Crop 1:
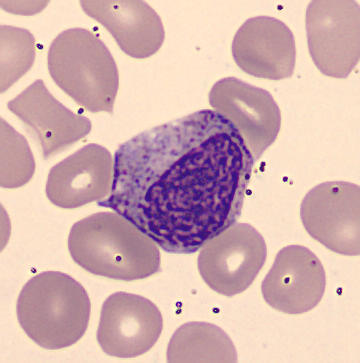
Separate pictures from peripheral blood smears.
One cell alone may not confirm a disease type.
Myelocyte.
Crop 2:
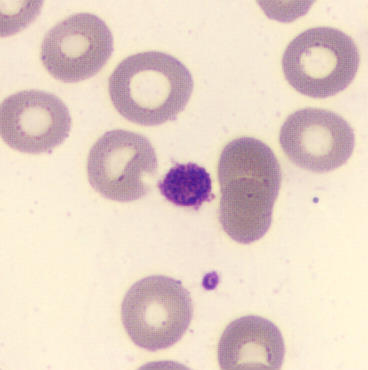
Giant platelet.
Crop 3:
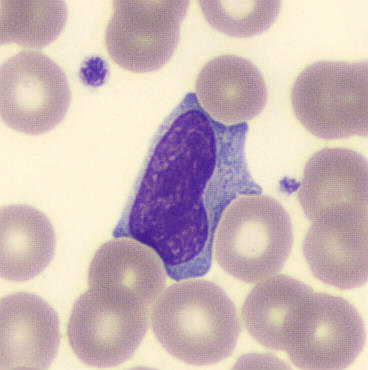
Hyperbasophilic/activated lymphocyte.
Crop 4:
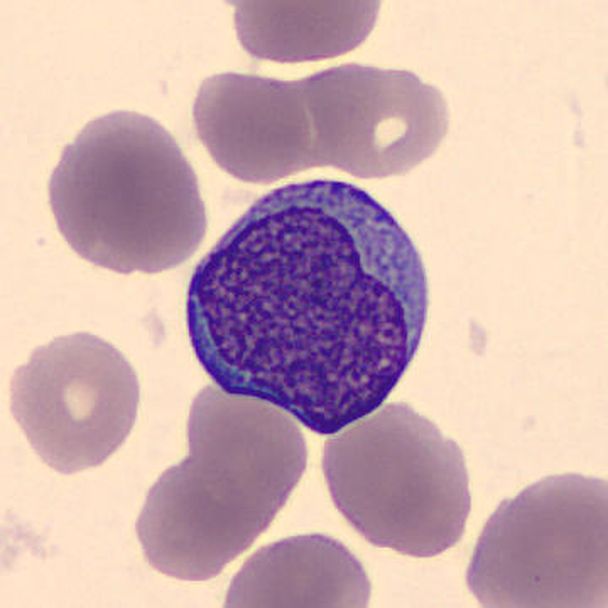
Myeloblast.